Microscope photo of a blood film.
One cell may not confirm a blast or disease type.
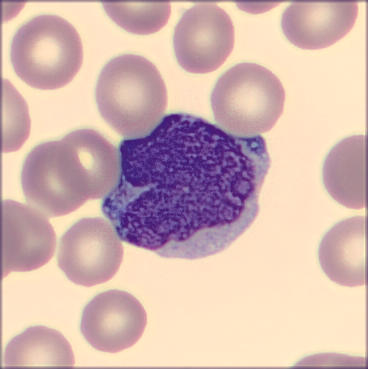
Classified as an acute promyelocytic leukemia (AML-M3) cell.